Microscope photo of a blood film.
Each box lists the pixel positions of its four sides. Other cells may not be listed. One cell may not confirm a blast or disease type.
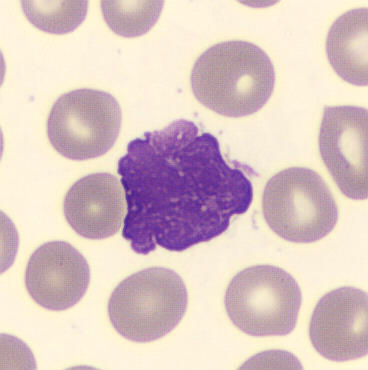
left=113, top=118, right=256, bottom=256: lysed cell